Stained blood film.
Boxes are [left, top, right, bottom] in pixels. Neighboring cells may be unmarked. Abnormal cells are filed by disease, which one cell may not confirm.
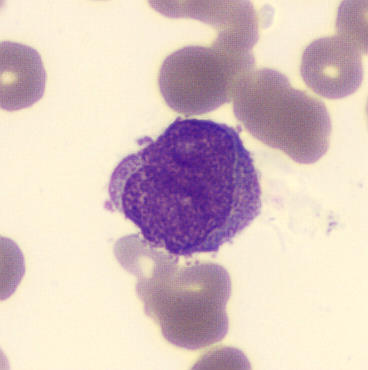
Acute promyelocytic leukemia (AML-M3) cell: [103, 116, 264, 259]